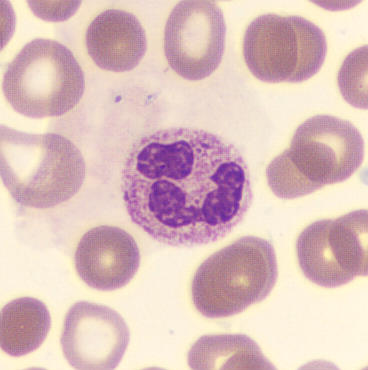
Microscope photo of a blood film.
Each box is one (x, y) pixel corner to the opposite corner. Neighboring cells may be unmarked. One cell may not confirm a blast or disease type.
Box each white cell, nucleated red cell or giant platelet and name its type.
Neutrophil: (121, 123) to (255, 251)